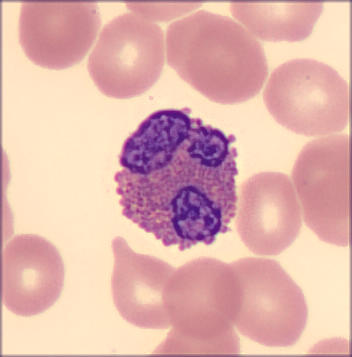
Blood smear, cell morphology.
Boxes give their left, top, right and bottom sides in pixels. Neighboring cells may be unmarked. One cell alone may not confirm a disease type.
Eosinophil: left=114, top=105, right=241, bottom=250